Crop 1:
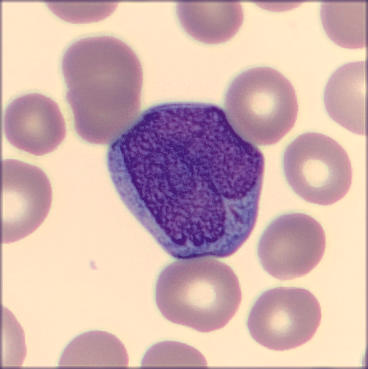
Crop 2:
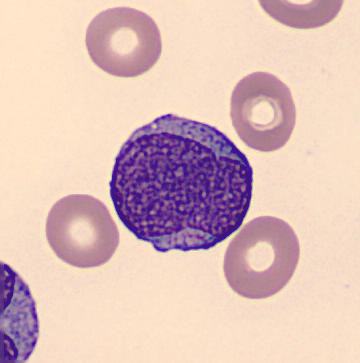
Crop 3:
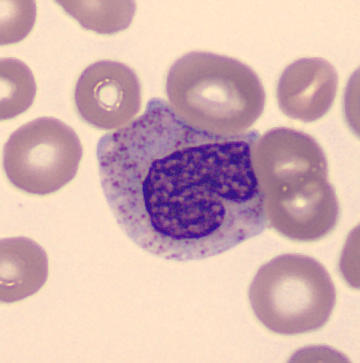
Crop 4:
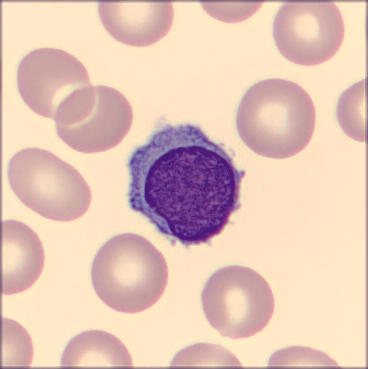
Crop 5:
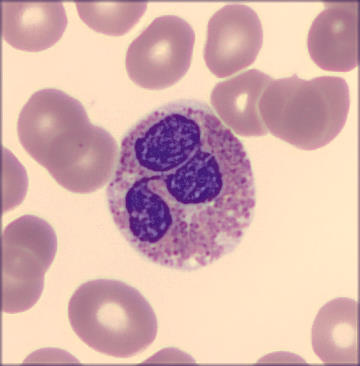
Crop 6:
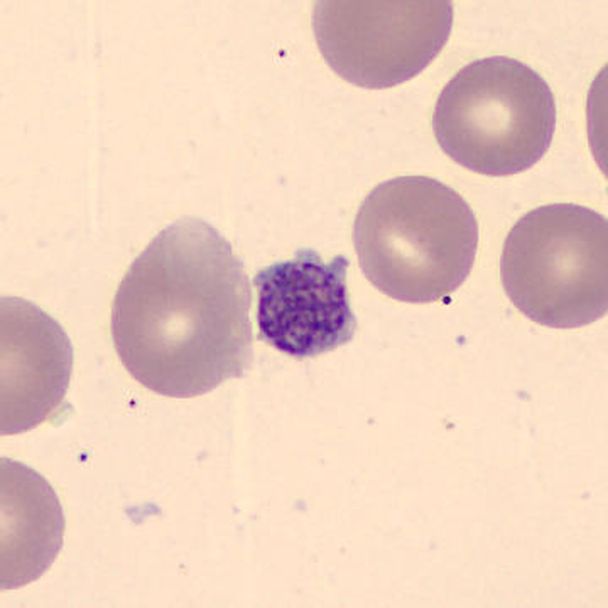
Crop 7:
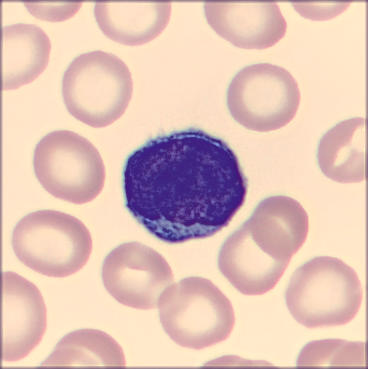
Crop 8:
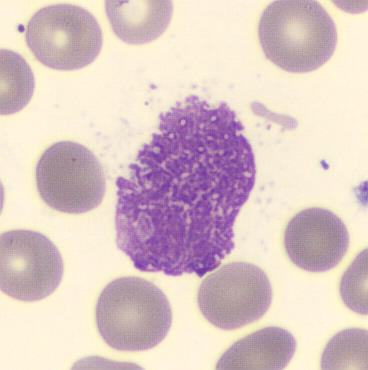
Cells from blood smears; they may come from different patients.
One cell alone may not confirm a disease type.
Crop 1: myeloblast
Crop 2: monoblast
Crop 3: metamyelocyte
Crop 4: lymphocyte
Crop 5: eosinophil
Crop 6: giant platelet
Crop 7: Sézary cell
Crop 8: lysed cell